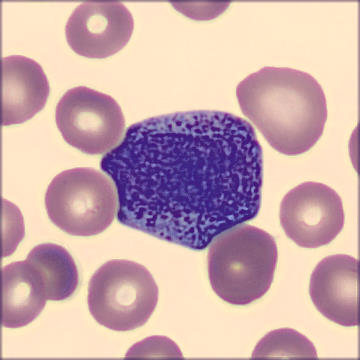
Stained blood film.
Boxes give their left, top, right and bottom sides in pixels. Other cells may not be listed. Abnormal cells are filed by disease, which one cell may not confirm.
Acute promyelocytic leukemia (AML-M3) cell: left=101, top=105, right=266, bottom=251